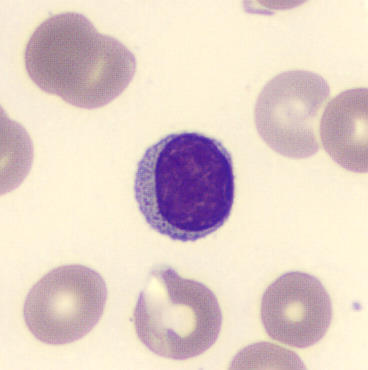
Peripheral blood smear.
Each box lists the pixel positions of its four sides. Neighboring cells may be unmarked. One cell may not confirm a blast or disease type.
left=132, top=127, right=240, bottom=244: lymphocyte